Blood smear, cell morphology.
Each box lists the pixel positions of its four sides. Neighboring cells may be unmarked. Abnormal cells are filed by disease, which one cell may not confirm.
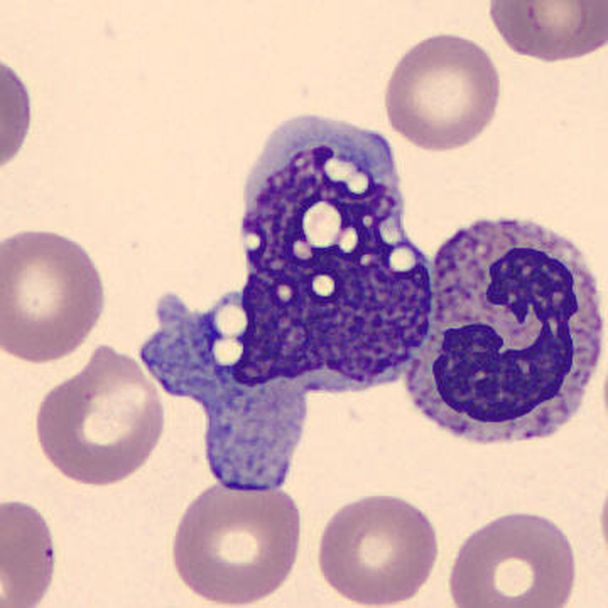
left=146, top=88, right=371, bottom=399: monocyte
left=401, top=212, right=608, bottom=446: neutrophil